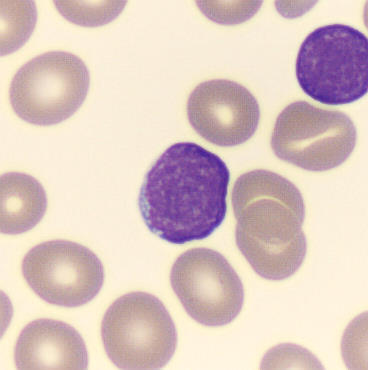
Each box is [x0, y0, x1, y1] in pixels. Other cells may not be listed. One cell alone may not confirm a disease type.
Stained blood film.
[136, 139, 232, 245]: follicular lymphoma cell